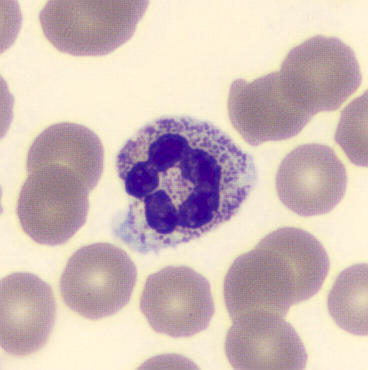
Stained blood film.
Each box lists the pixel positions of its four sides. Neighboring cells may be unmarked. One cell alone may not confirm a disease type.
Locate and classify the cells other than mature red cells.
Neutrophil: left=111, top=110, right=255, bottom=257